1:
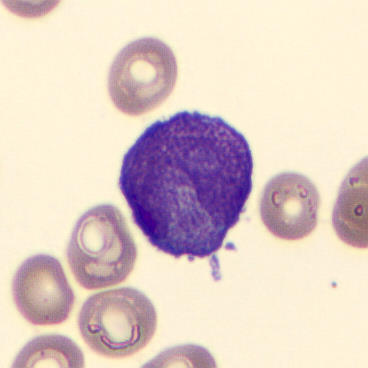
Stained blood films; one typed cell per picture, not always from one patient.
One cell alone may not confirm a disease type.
Acute promyelocytic leukemia (AML-M3) cell.
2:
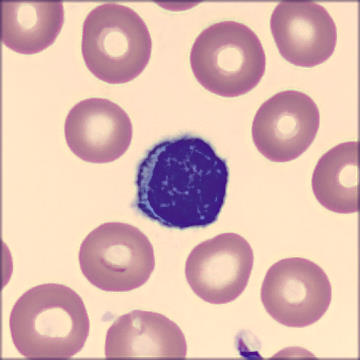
Chronic lymphocytic leukemia cell.
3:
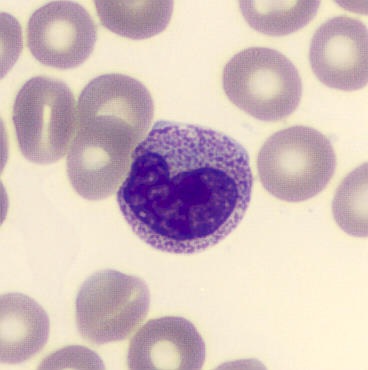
Metamyelocyte.